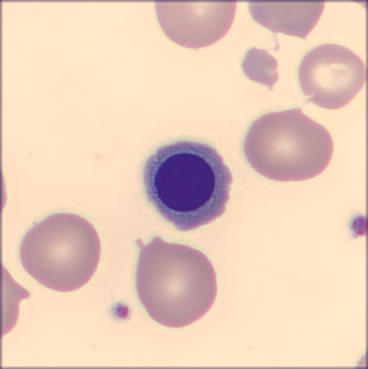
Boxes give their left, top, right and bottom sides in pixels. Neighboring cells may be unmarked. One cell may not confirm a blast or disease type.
Blood smear, cell morphology.
left=142, top=136, right=231, bottom=230: erythroblast